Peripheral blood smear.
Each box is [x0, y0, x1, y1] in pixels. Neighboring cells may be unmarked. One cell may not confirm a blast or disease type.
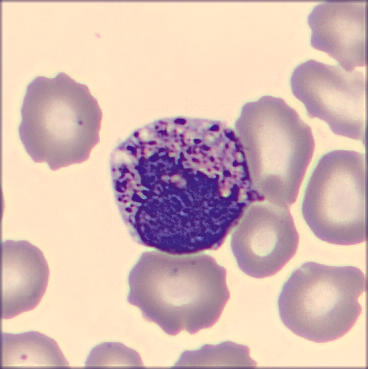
[106, 113, 249, 259]: basophil